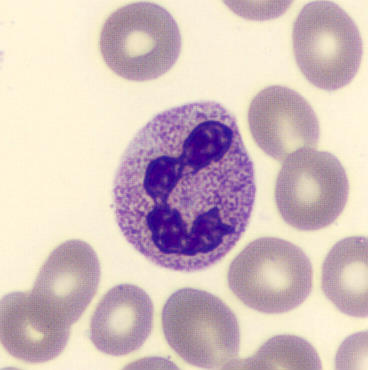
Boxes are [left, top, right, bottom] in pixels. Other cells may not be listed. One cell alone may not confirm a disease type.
Stained blood film.
Neutrophil: [109, 100, 259, 274]